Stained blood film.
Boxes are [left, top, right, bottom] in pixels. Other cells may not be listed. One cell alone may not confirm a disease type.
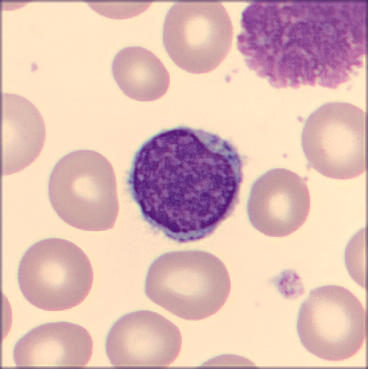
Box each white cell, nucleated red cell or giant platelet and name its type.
Marginal zone lymphoma cell: [126, 124, 244, 242]
Lysed cell: [236, 0, 359, 92]